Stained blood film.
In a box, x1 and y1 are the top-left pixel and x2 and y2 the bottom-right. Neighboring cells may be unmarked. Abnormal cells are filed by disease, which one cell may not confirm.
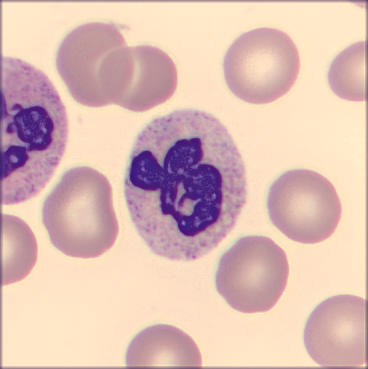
x1=121 y1=107 x2=248 y2=259: neutrophil